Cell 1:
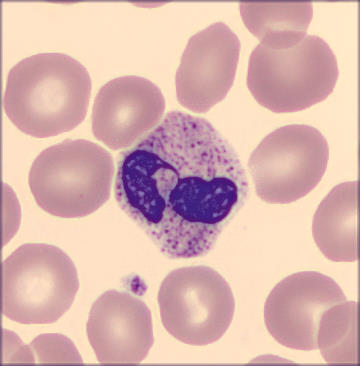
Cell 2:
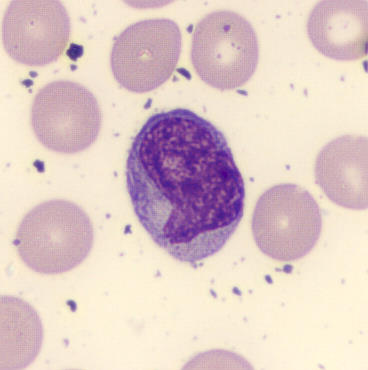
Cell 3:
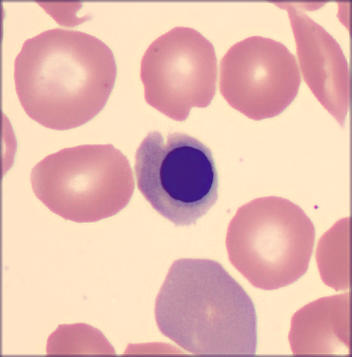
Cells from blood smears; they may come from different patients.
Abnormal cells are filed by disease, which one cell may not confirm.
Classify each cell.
Cell 1: neutrophil
Cell 2: lymphoblast
Cell 3: erythroblast